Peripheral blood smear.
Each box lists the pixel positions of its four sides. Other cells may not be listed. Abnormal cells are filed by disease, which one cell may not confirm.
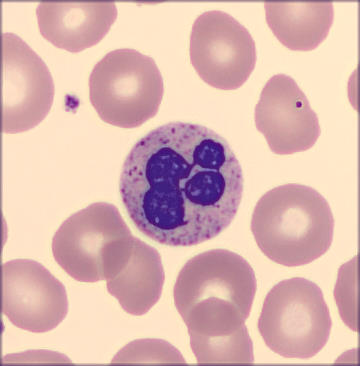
Neutrophil: left=118, top=119, right=245, bottom=248